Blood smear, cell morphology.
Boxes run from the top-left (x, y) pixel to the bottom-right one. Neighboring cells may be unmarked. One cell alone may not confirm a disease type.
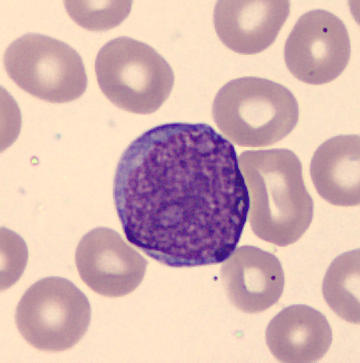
Lymphoblast: (109, 120) to (250, 269)